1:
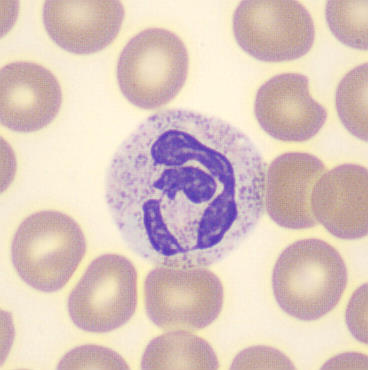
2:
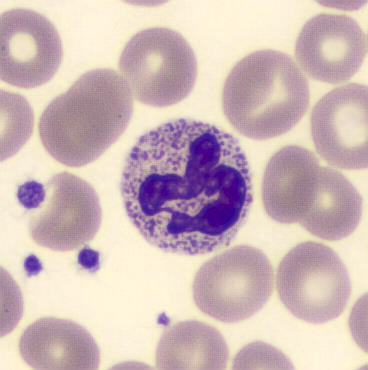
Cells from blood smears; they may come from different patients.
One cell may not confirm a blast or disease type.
1: neutrophil
2: neutrophil